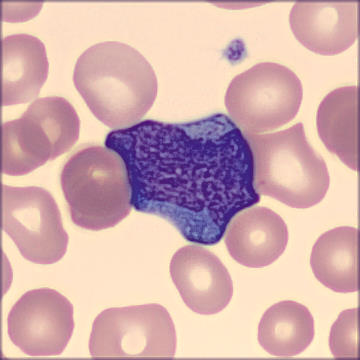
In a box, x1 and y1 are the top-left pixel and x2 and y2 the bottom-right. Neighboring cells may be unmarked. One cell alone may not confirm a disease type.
Stained blood film.
x1=106 y1=111 x2=260 y2=243: lymphoblast